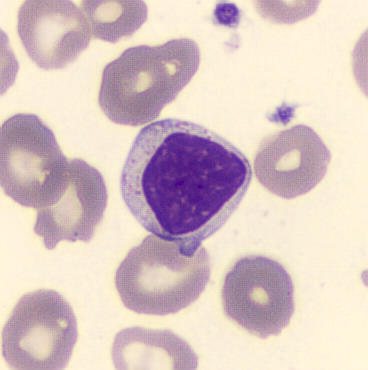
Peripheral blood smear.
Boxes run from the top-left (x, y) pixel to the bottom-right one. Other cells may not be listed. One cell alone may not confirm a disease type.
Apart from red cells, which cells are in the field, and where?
Lymphocyte: (119, 108) to (250, 241)